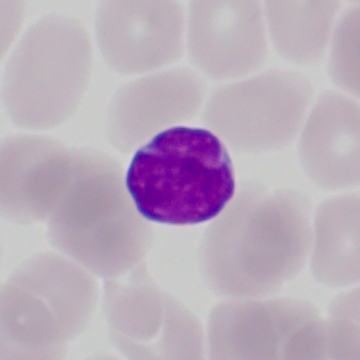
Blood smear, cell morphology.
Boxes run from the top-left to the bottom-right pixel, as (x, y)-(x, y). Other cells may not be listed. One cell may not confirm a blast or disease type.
(123, 123)-(238, 227): follicular lymphoma cell